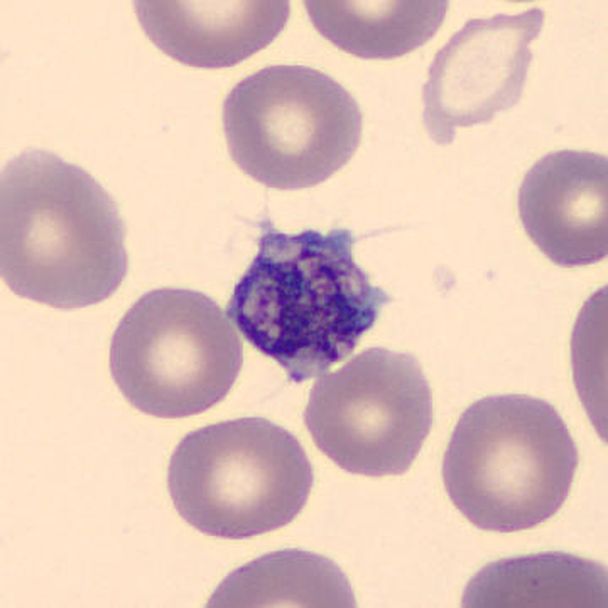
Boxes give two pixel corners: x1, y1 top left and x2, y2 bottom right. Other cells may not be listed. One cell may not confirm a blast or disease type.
Stained blood film.
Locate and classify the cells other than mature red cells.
Giant platelet: x1=229 y1=222 x2=381 y2=380